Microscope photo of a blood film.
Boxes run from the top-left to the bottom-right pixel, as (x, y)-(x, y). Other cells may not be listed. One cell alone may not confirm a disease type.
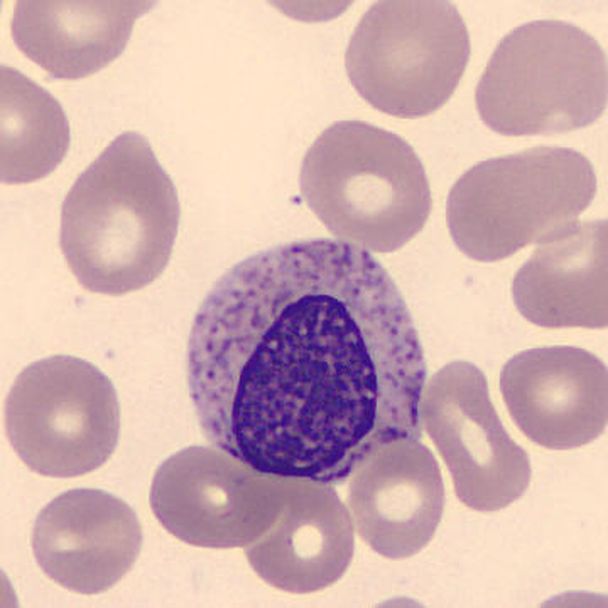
(183, 234)-(427, 485): myelocyte